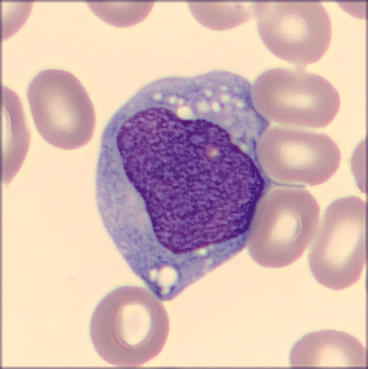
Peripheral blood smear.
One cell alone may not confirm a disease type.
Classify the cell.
Monoblast.